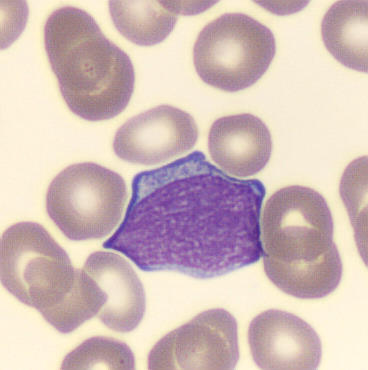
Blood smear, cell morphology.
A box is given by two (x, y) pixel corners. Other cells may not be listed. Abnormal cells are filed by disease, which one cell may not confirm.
Undifferentiated blast: (104, 147)-(268, 282)